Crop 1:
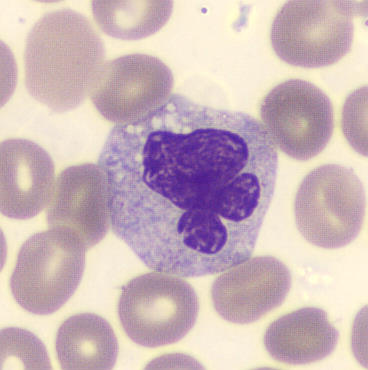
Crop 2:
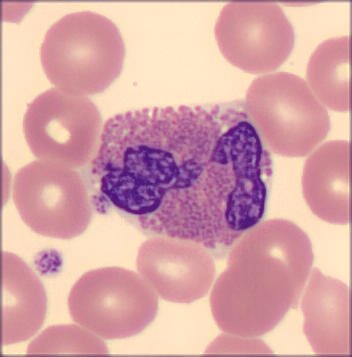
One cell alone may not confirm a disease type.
Stained blood films; one typed cell per picture, not always from one patient.
Crop 1: monocyte
Crop 2: eosinophil